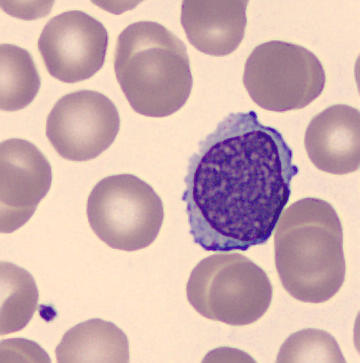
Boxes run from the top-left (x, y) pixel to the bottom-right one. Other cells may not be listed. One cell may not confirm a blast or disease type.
Peripheral blood smear.
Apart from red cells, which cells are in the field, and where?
Hyperbasophilic/activated lymphocyte: (180, 110) to (295, 254)